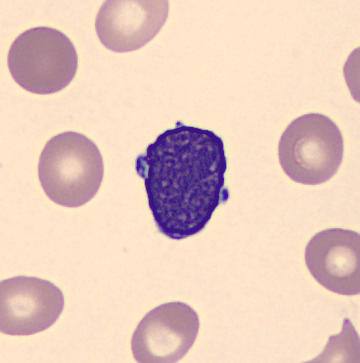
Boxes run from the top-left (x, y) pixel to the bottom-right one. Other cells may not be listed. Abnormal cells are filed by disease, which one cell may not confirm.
Stained blood film.
(135, 121) to (228, 240): lymphocyte